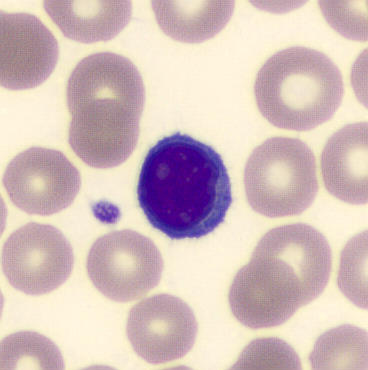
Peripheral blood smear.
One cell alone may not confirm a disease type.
Lymphocyte.